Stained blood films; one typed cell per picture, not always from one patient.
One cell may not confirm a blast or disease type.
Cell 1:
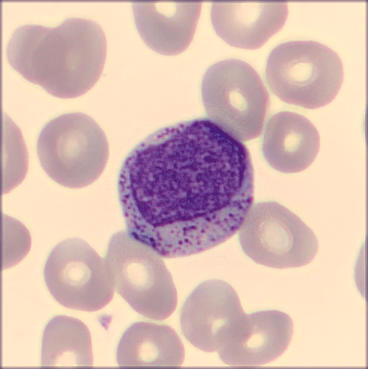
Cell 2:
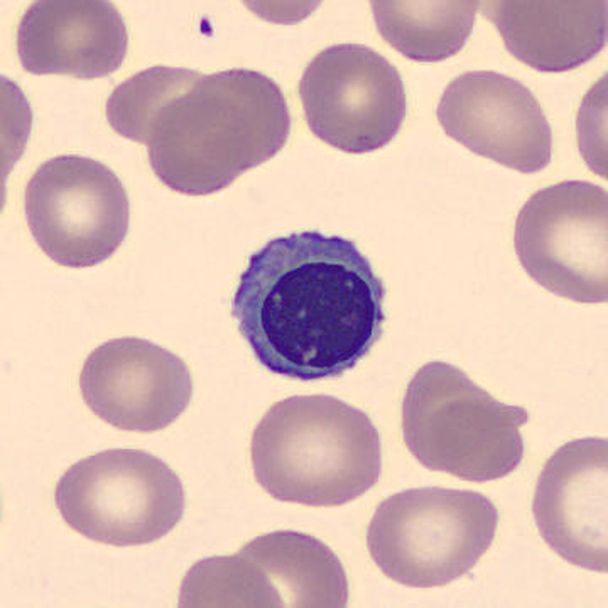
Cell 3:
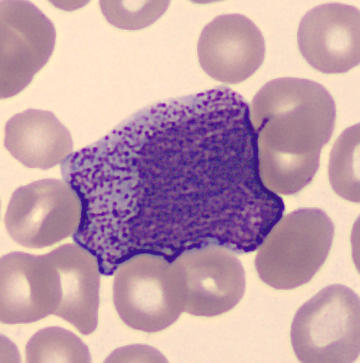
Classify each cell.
Cell 1: myelocyte
Cell 2: erythroblast
Cell 3: promyelocyte